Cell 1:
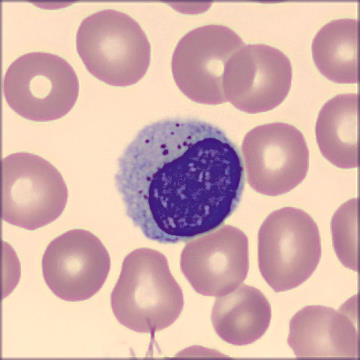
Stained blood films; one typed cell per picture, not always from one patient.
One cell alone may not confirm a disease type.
Large granular lymphocyte.
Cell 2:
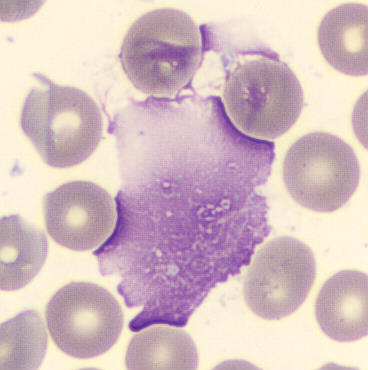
Lysed cell.